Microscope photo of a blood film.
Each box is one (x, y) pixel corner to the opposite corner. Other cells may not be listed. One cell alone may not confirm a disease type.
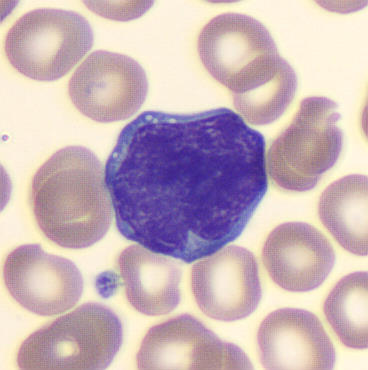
Mantle cell lymphoma cell: (100, 101) to (274, 265)